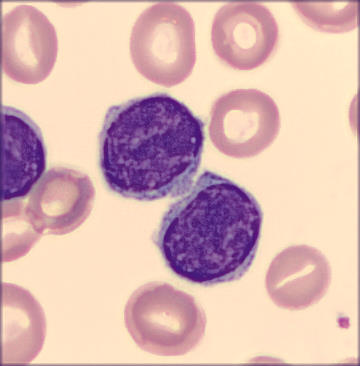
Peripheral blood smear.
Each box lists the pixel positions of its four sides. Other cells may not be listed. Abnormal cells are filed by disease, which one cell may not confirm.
Chronic lymphocytic leukemia cell: left=94, top=91, right=205, bottom=202
Chronic lymphocytic leukemia cell: left=154, top=169, right=263, bottom=286